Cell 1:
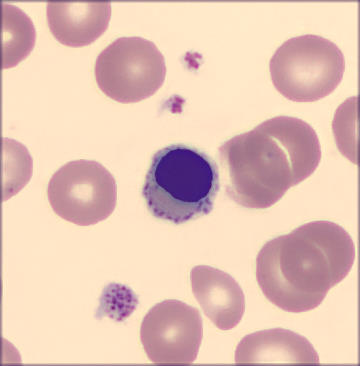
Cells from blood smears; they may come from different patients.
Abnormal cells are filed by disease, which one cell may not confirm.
Erythroblast.
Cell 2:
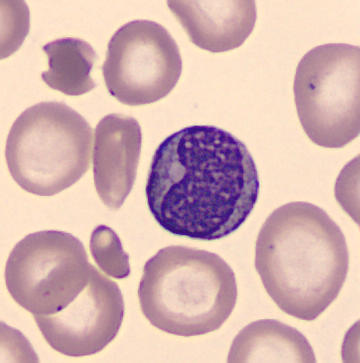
Metamyelocyte.
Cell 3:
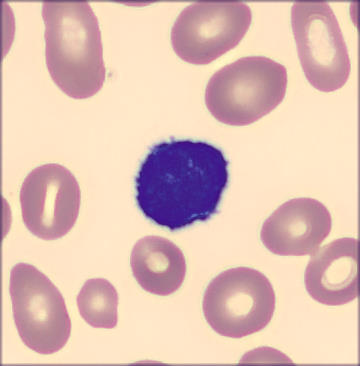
Lymphocyte.
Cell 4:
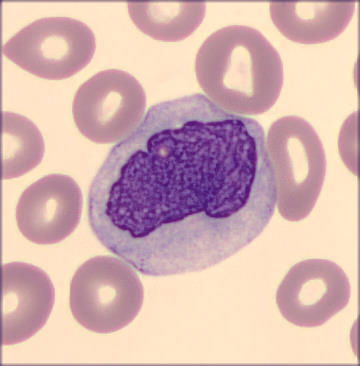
Monocyte.
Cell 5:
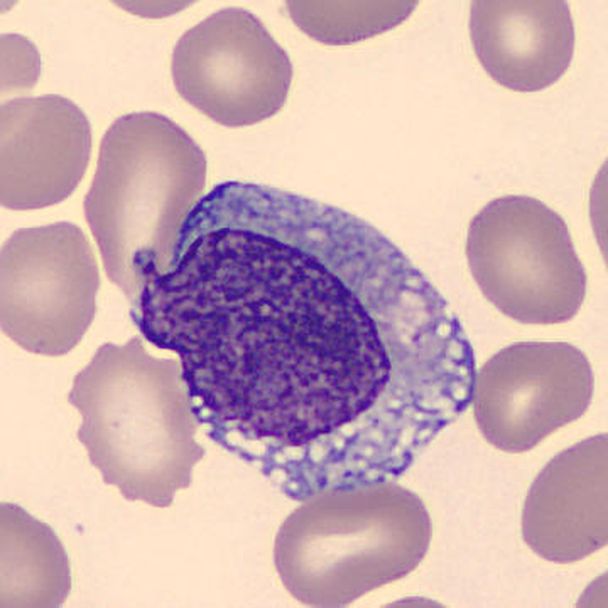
Monoblast.
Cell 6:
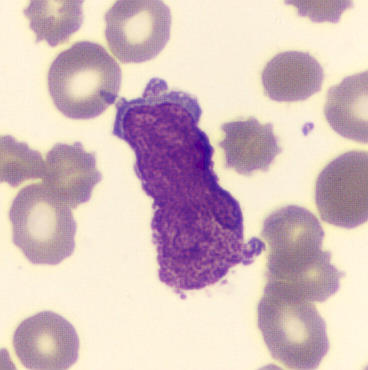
Acute promyelocytic leukemia (AML-M3) cell.